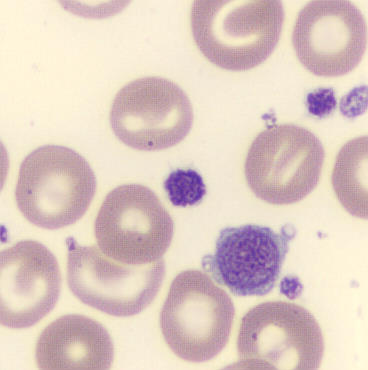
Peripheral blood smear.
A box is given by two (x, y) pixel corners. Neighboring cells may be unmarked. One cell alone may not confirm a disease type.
(209, 221)-(294, 296): giant platelet